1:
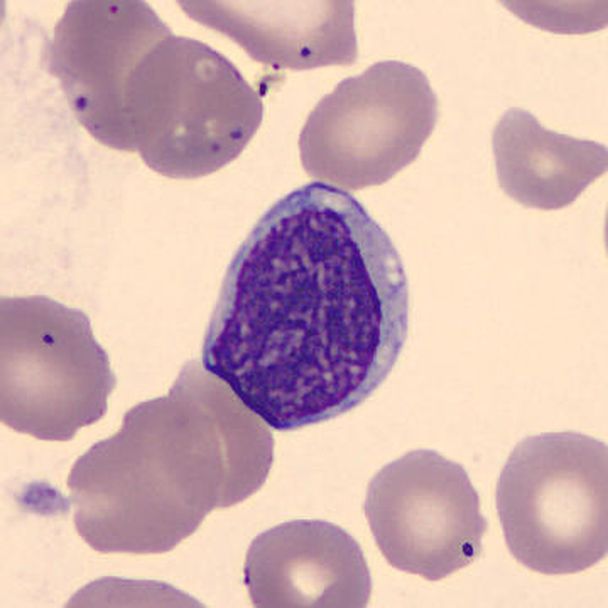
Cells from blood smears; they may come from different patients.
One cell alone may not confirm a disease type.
Lymphocyte.
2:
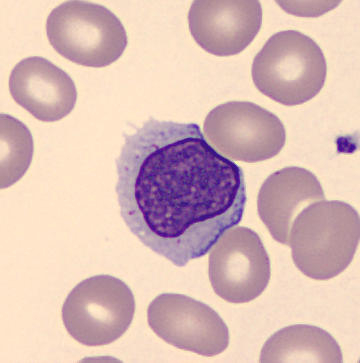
Large granular lymphocyte.